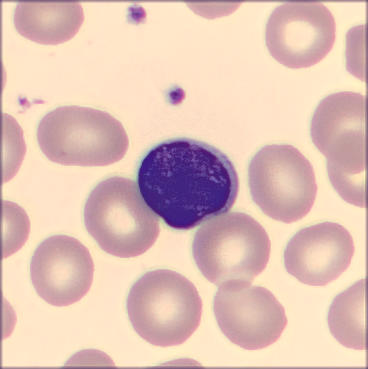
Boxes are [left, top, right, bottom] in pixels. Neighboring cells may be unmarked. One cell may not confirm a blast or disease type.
Microscope photo of a blood film.
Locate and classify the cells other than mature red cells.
Chronic lymphocytic leukemia cell: [134, 135, 238, 230]